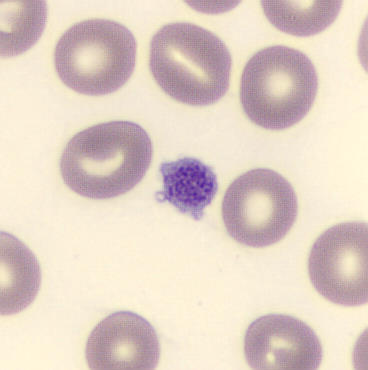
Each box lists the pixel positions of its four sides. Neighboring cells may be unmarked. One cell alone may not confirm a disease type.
Peripheral blood smear.
Giant platelet: left=143, top=145, right=235, bottom=227